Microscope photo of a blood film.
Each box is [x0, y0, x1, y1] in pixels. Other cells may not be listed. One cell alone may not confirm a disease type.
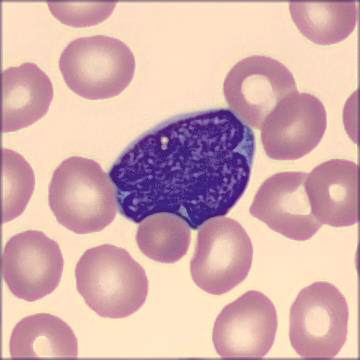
Undifferentiated blast: [109, 106, 257, 232]